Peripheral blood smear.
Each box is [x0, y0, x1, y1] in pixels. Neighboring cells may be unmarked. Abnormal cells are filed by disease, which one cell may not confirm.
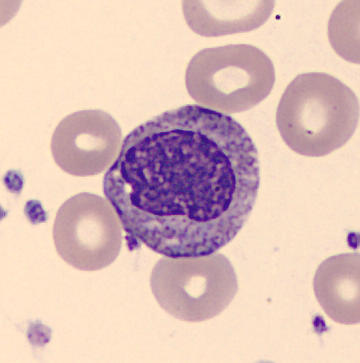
Myelocyte: [102, 102, 261, 258]